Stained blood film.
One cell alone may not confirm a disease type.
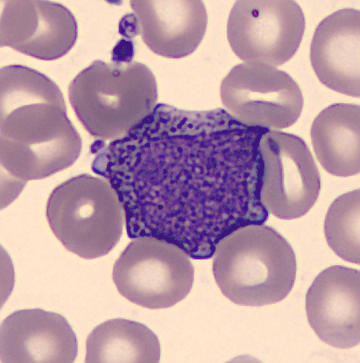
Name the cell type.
Promyelocyte.